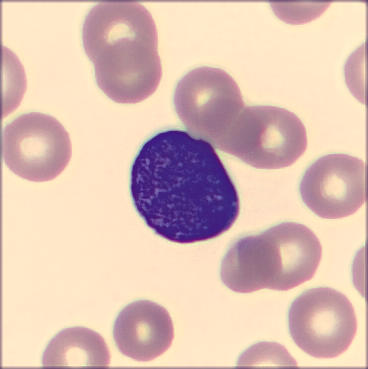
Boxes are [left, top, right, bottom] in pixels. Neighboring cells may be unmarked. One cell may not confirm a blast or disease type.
Microscope photo of a blood film.
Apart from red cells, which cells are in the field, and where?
Lymphoblast: [127, 127, 240, 244]